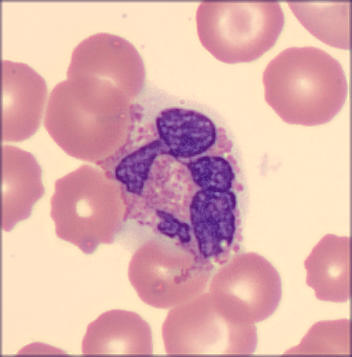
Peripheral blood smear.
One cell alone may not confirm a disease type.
Classified as an eosinophil.